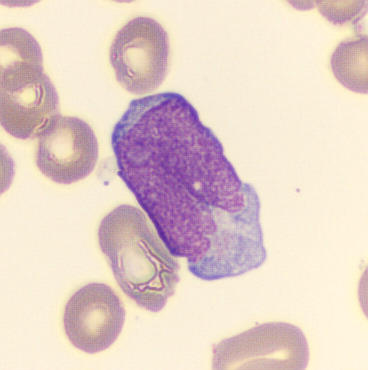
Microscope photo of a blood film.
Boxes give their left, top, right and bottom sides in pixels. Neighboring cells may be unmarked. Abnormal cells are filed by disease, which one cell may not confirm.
Acute promyelocytic leukemia (AML-M3) cell: left=109, top=86, right=267, bottom=286